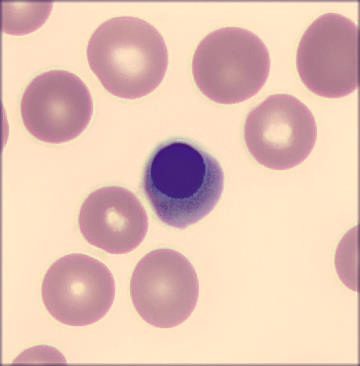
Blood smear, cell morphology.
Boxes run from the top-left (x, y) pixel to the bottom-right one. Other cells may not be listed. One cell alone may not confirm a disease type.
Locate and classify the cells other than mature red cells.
Erythroblast: (140, 137) to (225, 227)